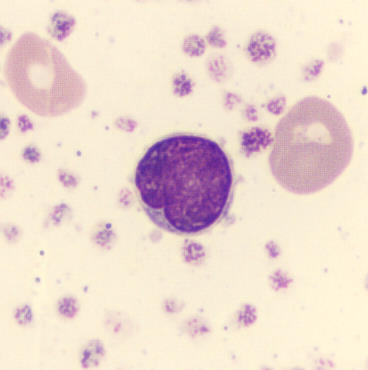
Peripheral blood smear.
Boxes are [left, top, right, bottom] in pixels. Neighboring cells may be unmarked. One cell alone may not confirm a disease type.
[134, 131, 234, 236]: Sézary cell